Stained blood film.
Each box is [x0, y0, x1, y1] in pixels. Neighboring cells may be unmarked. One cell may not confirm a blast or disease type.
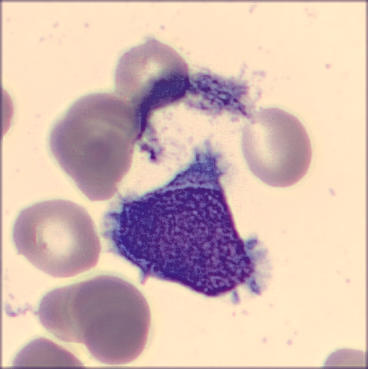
Acute promyelocytic leukemia (AML-M3) cell: [101, 152, 264, 298]